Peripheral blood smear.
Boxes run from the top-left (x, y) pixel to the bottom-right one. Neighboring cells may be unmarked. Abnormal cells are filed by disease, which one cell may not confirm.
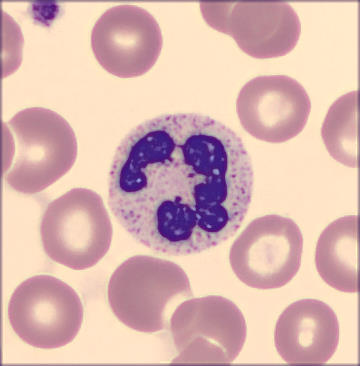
Neutrophil: (106, 111) to (254, 258)